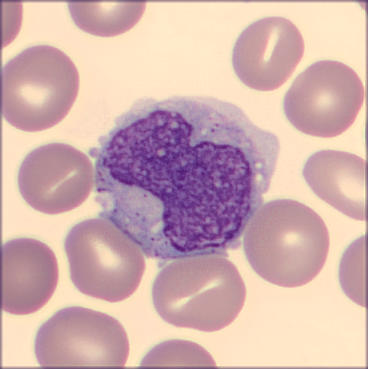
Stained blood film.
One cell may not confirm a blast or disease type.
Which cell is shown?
This is a monocyte.